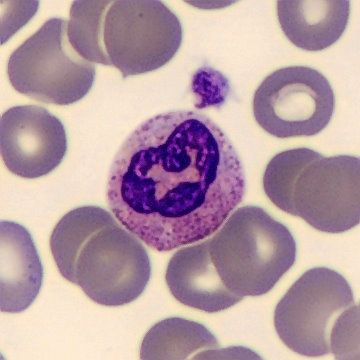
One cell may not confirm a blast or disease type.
Blood smear, cell morphology.
Neutrophil.